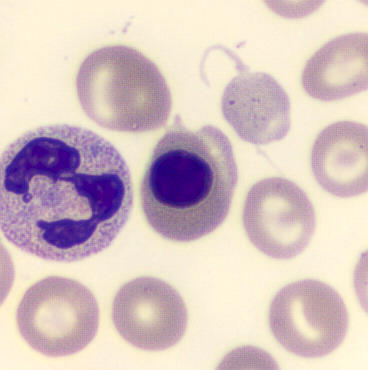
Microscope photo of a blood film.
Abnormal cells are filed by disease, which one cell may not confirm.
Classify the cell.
Erythroblast.